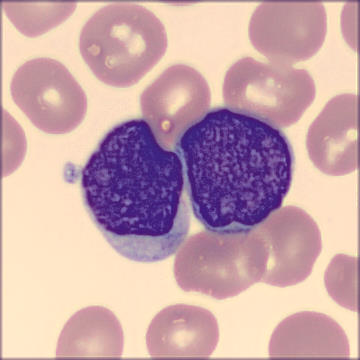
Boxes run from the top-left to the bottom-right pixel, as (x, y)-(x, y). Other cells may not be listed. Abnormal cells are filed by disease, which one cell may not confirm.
Microscope photo of a blood film.
(79, 116)-(190, 263): undifferentiated blast
(180, 106)-(294, 234): undifferentiated blast